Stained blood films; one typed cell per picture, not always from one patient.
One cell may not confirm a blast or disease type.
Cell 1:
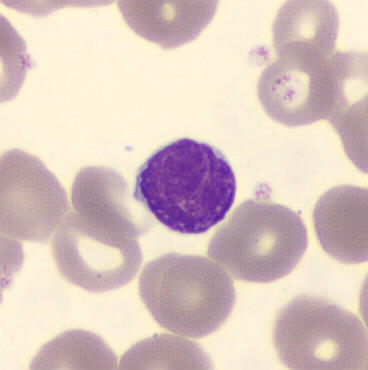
Sézary cell.
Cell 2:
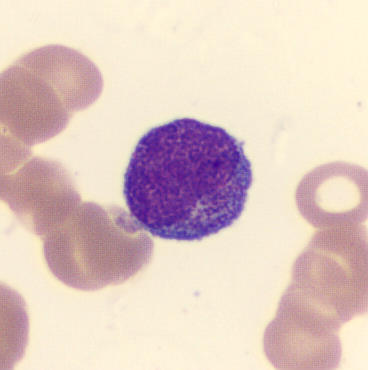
Acute promyelocytic leukemia (AML-M3) cell.